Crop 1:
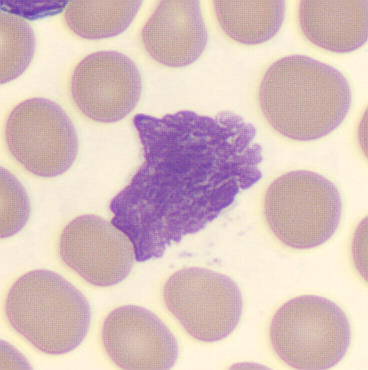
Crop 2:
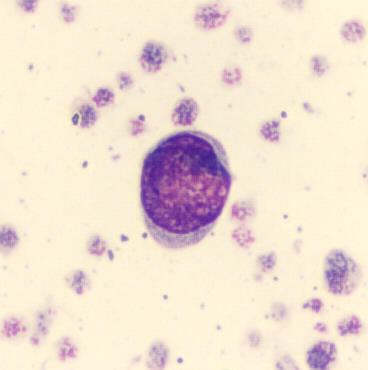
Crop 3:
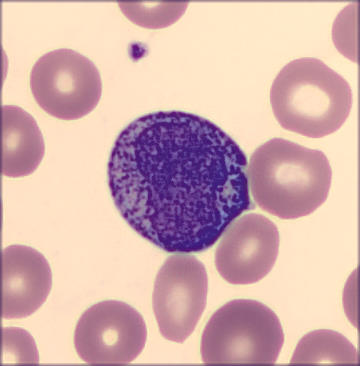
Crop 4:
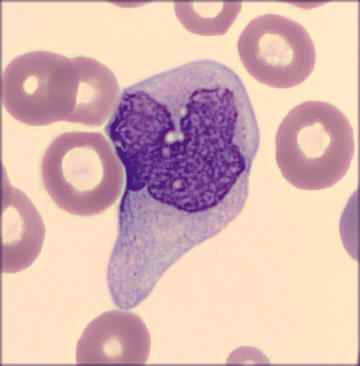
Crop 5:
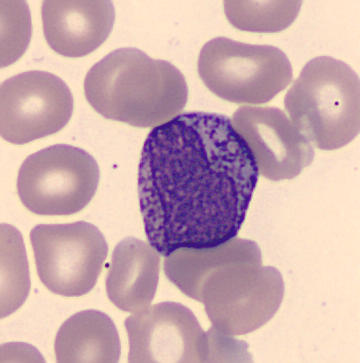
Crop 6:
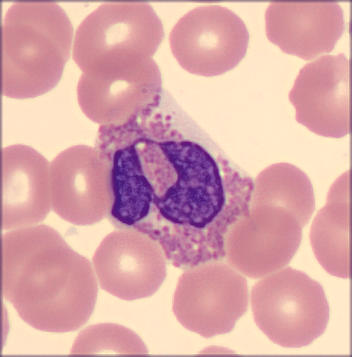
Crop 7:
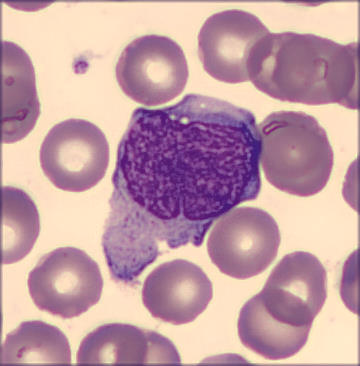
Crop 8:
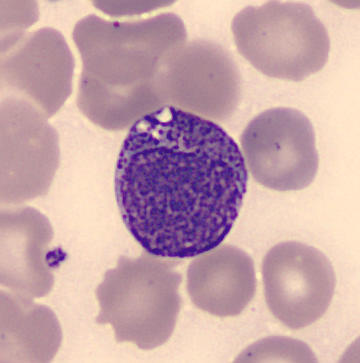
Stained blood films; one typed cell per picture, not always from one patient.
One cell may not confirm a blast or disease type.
Crop 1: lysed cell
Crop 2: Sézary cell
Crop 3: promyelocyte
Crop 4: monocyte
Crop 5: myelocyte
Crop 6: eosinophil
Crop 7: hyperbasophilic/activated lymphocyte
Crop 8: promyelocyte